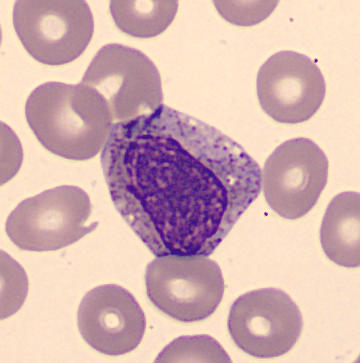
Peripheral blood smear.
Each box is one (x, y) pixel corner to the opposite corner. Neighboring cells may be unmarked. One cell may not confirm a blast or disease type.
Myelocyte: (101, 103) to (261, 258)